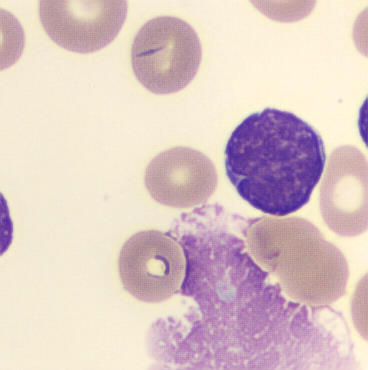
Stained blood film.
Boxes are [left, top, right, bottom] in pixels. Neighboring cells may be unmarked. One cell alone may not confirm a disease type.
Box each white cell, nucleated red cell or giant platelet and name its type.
Lysed cell: [144, 210, 368, 370]
Mantle cell lymphoma cell: [223, 104, 325, 216]